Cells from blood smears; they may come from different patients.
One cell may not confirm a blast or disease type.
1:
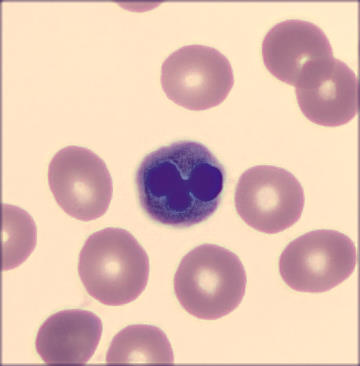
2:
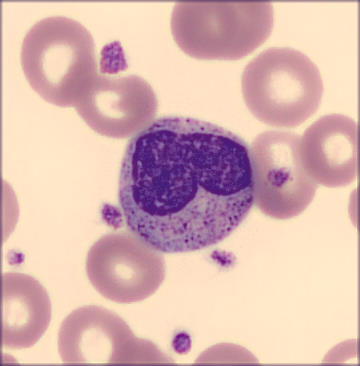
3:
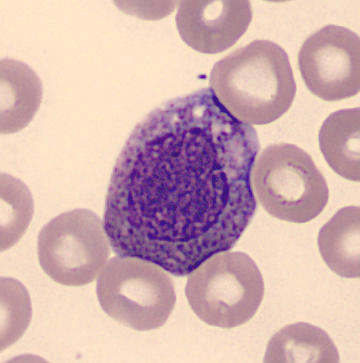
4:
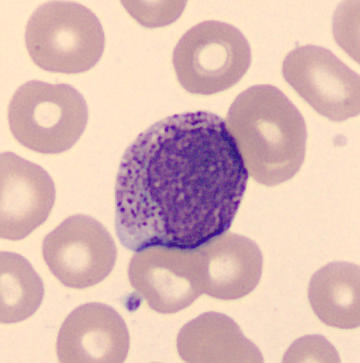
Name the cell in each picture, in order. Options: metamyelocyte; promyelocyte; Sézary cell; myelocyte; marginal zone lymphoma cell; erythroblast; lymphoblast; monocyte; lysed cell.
1: erythroblast
2: metamyelocyte
3: promyelocyte
4: myelocyte